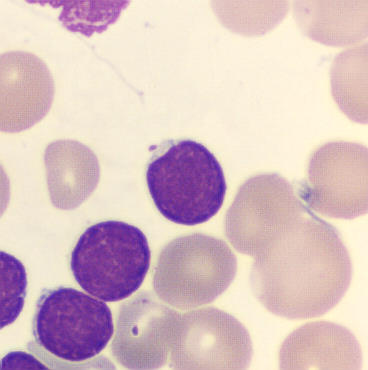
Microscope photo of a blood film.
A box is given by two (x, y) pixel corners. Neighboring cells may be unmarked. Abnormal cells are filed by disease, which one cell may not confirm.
3 cells are marked: follicular lymphoma cell (3).
(20, 264)-(119, 358): follicular lymphoma cell
(58, 208)-(157, 293): follicular lymphoma cell
(143, 137)-(228, 226): follicular lymphoma cell